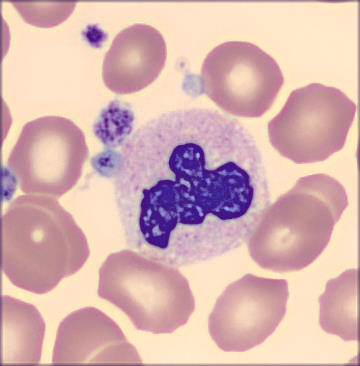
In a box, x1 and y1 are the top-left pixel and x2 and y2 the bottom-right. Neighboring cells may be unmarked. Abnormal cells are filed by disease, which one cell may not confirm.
Peripheral blood smear.
x1=112 y1=107 x2=269 y2=268: neutrophil